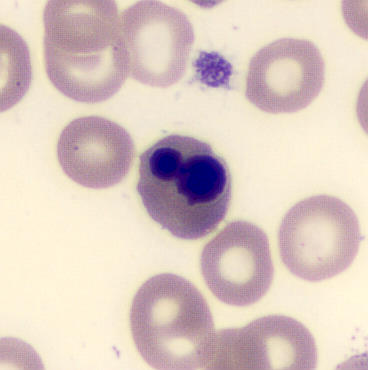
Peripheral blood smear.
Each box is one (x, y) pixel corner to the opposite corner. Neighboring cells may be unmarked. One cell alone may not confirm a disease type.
(135, 132) to (233, 240): erythroblast